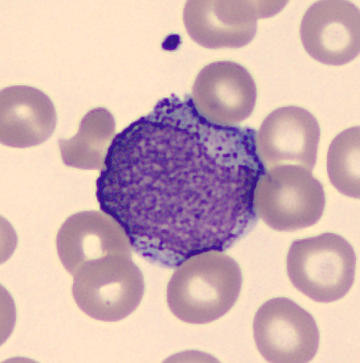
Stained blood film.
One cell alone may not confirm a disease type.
The cell is a promyelocyte.